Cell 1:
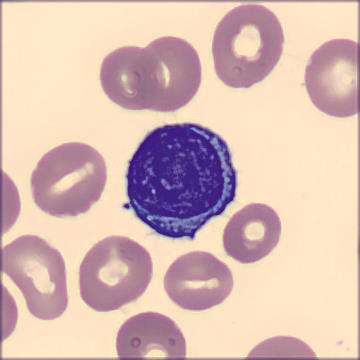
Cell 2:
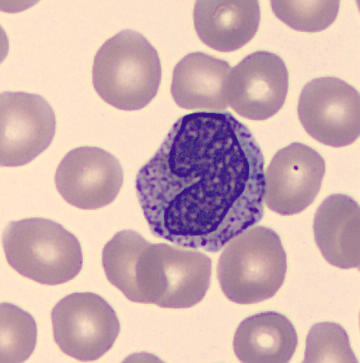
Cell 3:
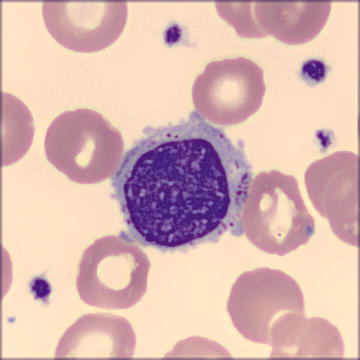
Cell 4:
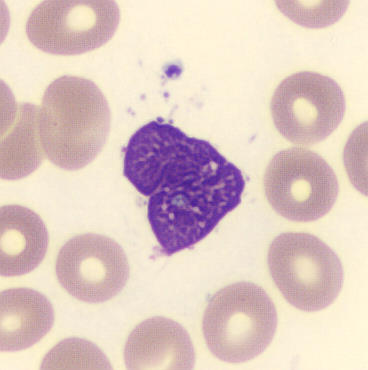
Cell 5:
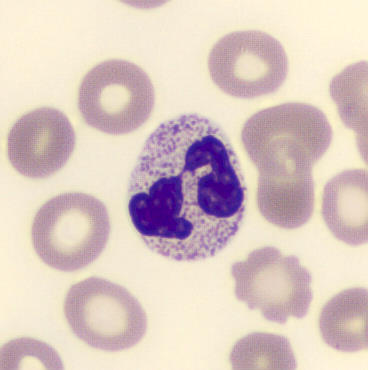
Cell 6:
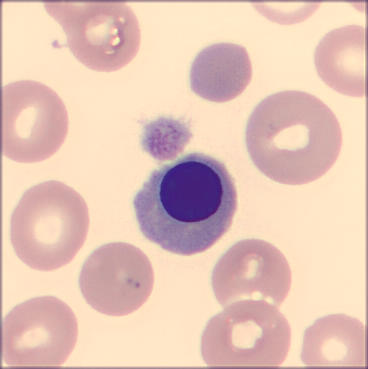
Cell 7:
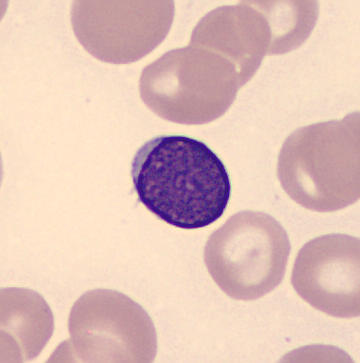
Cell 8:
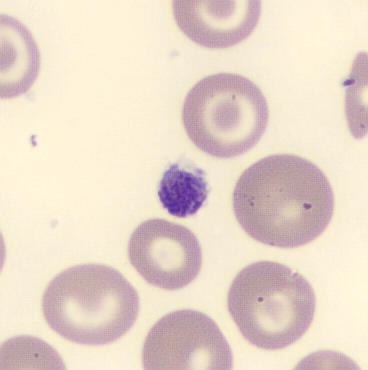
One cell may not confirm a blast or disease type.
Stained blood films; one typed cell per picture, not always from one patient.
Cell 1: mantle cell lymphoma cell
Cell 2: metamyelocyte
Cell 3: large granular lymphocyte
Cell 4: mantle cell lymphoma cell
Cell 5: neutrophil
Cell 6: erythroblast
Cell 7: lymphocyte
Cell 8: giant platelet